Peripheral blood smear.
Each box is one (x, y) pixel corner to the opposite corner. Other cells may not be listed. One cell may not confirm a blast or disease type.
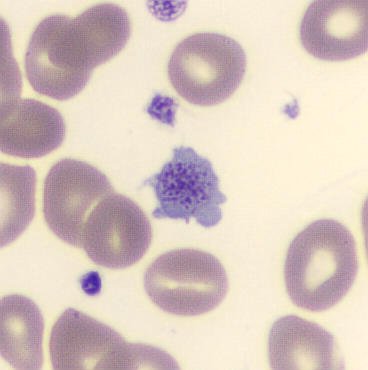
Giant platelet: (147, 144) to (226, 226)